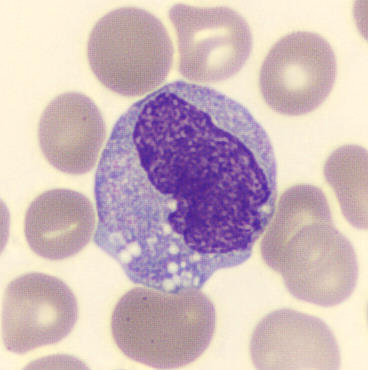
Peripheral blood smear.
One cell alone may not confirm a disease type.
Monocyte.